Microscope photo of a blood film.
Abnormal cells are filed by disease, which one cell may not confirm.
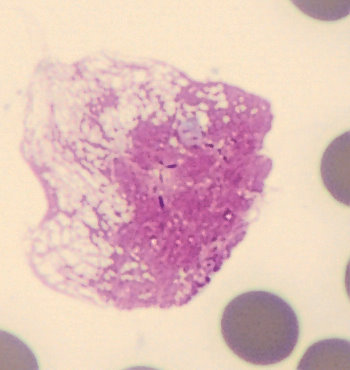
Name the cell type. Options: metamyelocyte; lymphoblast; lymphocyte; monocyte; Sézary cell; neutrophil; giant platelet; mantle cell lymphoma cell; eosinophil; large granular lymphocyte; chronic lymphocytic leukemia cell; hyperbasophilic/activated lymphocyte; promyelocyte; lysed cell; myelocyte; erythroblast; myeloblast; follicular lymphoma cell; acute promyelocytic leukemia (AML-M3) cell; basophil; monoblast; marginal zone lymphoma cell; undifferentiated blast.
Lysed cell.